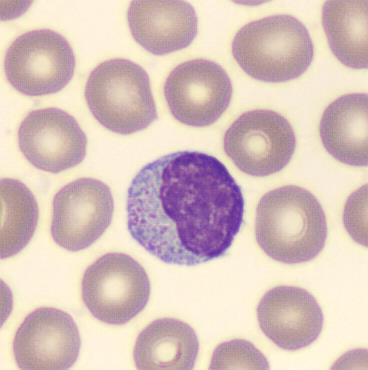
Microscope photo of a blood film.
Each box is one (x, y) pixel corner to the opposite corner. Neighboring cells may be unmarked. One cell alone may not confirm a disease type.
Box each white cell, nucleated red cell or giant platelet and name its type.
Large granular lymphocyte: (124, 146) to (247, 270)